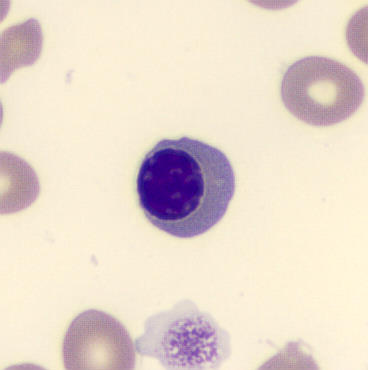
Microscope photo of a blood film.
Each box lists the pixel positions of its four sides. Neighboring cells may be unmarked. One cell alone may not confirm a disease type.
left=134, top=133, right=237, bottom=240: erythroblast